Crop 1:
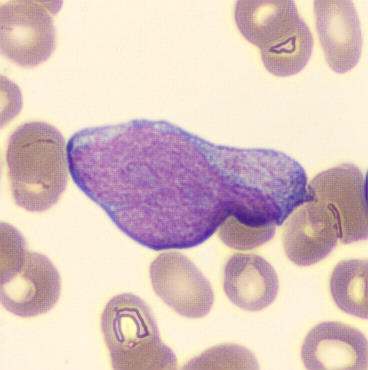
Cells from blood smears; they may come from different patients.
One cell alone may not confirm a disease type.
Acute promyelocytic leukemia (AML-M3) cell.
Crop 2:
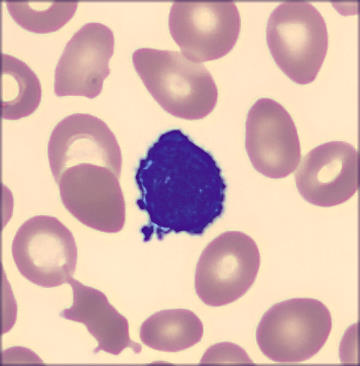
Lymphocyte.
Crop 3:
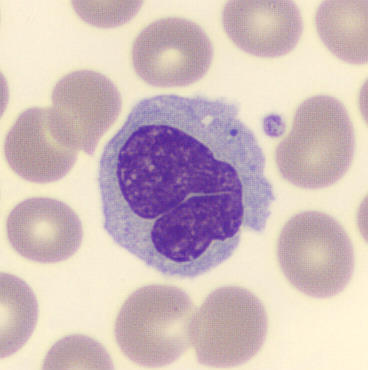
Monocyte.
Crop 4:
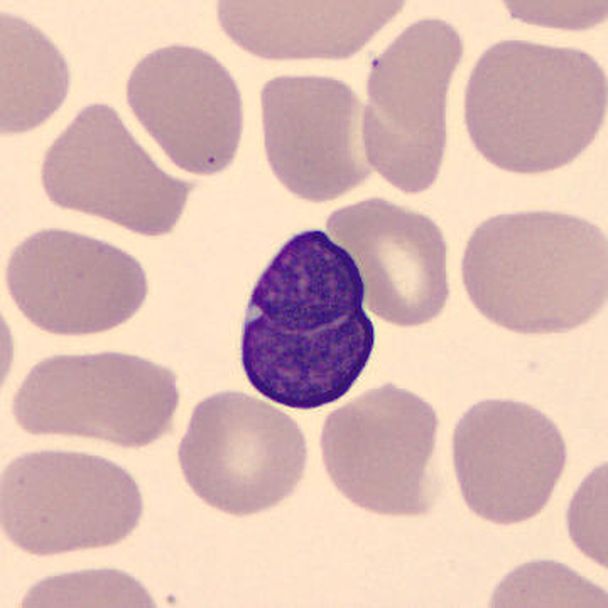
Follicular lymphoma cell.
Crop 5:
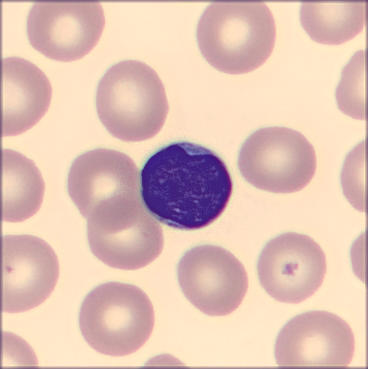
Chronic lymphocytic leukemia cell.
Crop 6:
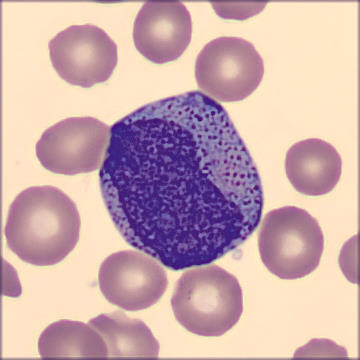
Acute promyelocytic leukemia (AML-M3) cell.
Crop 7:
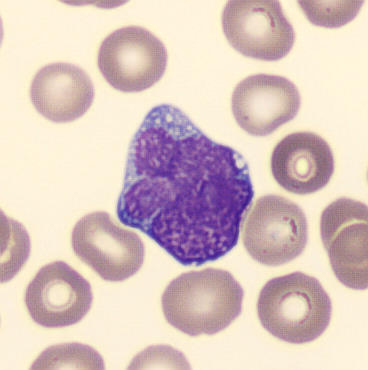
Lymphoblast.
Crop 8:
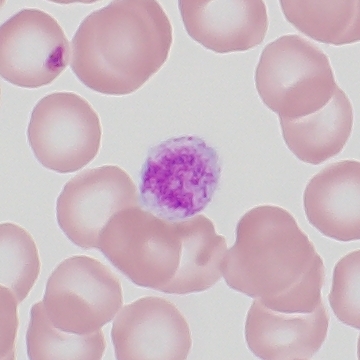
Giant platelet.